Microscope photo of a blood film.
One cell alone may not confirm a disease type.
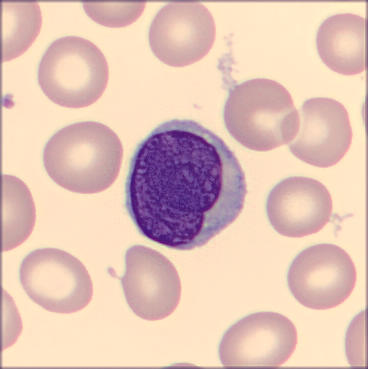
Sézary cell.